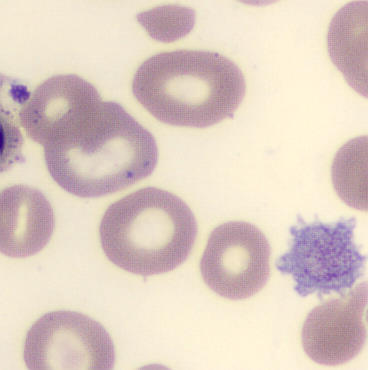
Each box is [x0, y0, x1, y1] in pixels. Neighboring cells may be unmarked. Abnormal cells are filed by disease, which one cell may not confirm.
Peripheral blood smear.
[274, 216, 366, 299]: giant platelet